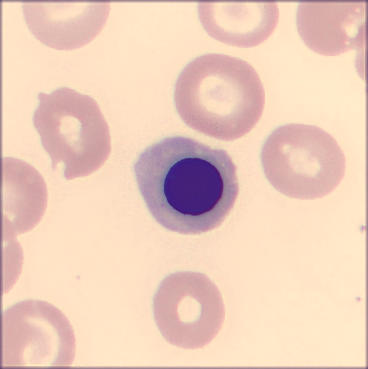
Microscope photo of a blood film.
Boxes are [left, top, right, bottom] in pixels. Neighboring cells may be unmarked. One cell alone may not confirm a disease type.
Erythroblast: [134, 134, 238, 237]